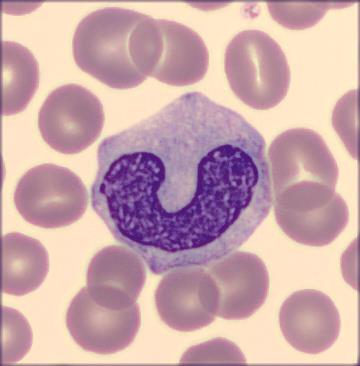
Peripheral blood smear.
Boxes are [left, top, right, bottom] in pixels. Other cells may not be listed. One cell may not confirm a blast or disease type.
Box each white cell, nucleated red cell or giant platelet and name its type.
Monocyte: [88, 91, 274, 276]